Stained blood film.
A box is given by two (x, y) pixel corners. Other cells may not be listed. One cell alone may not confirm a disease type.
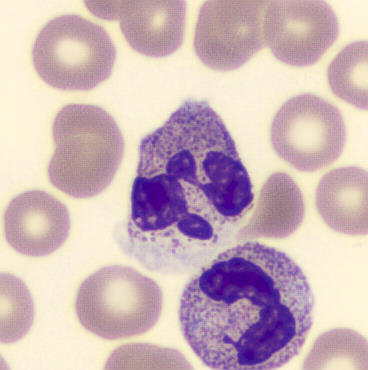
(120, 98)-(257, 275): neutrophil
(177, 240)-(316, 370): neutrophil